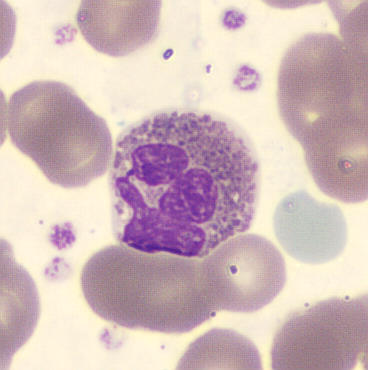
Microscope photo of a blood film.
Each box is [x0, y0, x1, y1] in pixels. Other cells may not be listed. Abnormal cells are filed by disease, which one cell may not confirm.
Eosinophil: [107, 105, 261, 258]